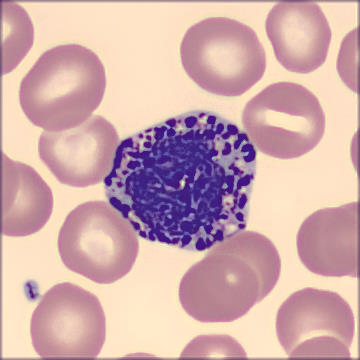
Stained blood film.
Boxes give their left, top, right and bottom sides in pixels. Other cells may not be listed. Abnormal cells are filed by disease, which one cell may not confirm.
Basophil: left=104, top=106, right=258, bottom=252